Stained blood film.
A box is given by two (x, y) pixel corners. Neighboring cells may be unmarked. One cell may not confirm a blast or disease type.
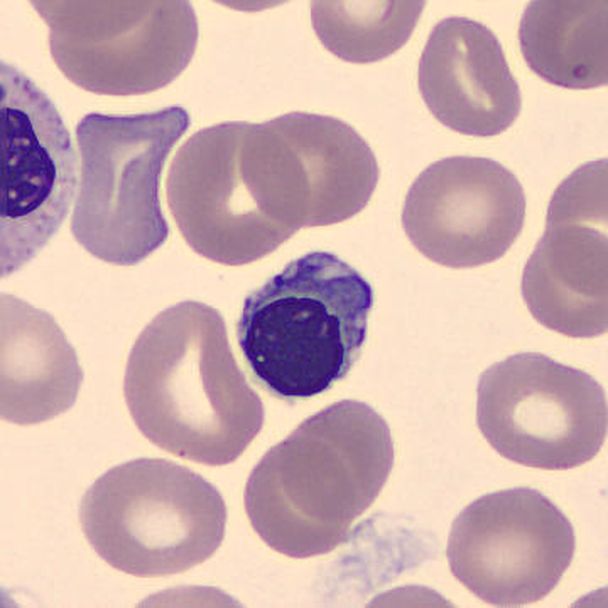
(235, 250)-(376, 397): erythroblast